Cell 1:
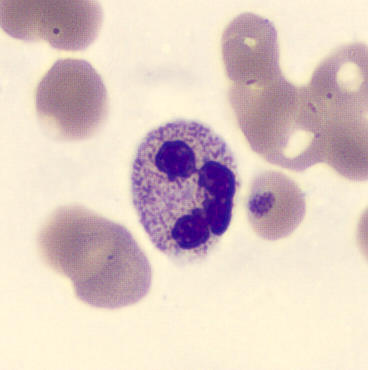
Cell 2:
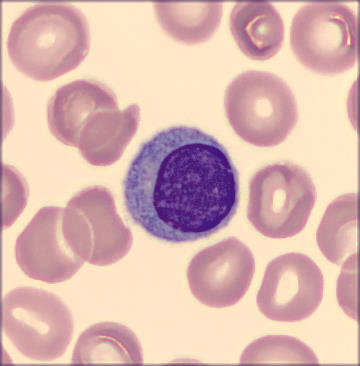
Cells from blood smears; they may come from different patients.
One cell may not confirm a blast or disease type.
Cell 1: neutrophil
Cell 2: lymphocyte